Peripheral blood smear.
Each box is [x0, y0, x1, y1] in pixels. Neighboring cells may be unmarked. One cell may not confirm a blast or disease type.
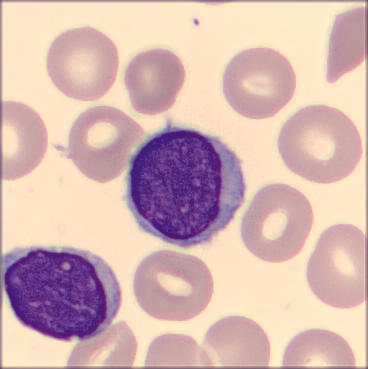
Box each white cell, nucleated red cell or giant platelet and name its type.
Chronic lymphocytic leukemia cell: [2, 242, 121, 341]
Chronic lymphocytic leukemia cell: [124, 123, 246, 248]